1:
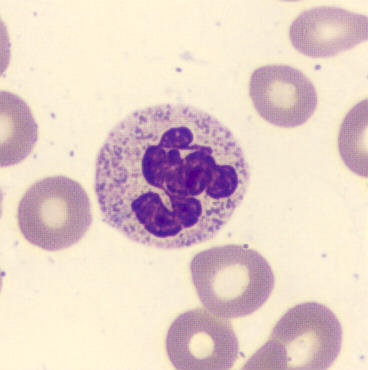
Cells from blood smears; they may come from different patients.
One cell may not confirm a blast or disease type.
Neutrophil.
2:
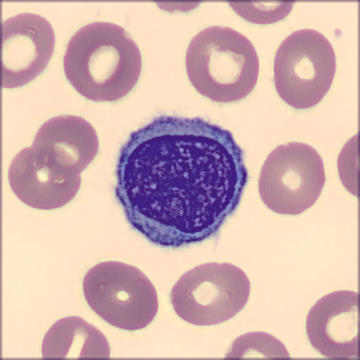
Mantle cell lymphoma cell.
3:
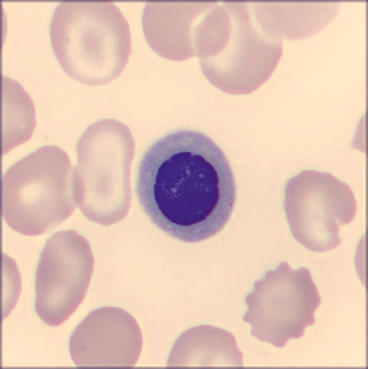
Erythroblast.
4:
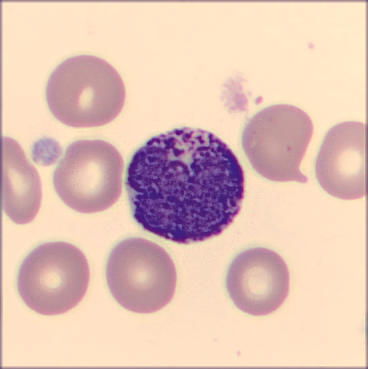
Basophil.